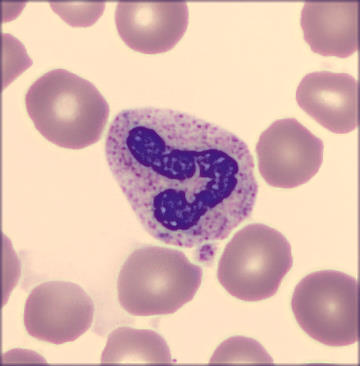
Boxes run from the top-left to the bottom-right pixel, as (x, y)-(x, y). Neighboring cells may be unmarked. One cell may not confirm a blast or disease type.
Blood smear, cell morphology.
Neutrophil: (103, 103)-(257, 249)